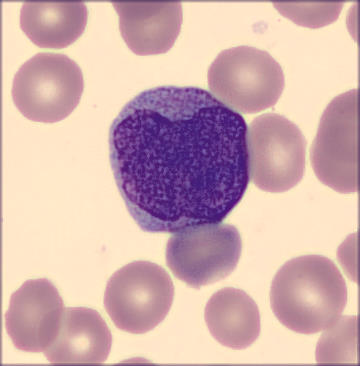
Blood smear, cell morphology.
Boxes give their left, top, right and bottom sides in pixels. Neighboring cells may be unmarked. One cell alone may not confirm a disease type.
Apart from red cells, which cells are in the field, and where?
Acute promyelocytic leukemia (AML-M3) cell: left=105, top=83, right=252, bottom=234